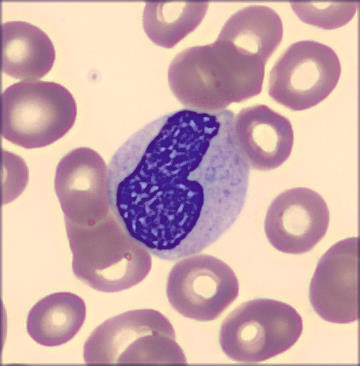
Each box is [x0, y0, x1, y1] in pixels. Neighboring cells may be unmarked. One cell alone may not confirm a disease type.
Peripheral blood smear.
Metamyelocyte: [106, 106, 251, 261]